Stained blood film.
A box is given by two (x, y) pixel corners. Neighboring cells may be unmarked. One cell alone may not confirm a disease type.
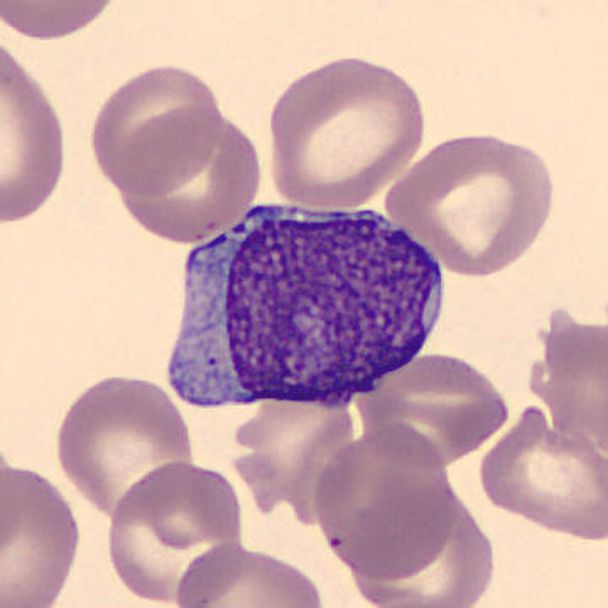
Myeloblast: (165, 199)-(439, 405)